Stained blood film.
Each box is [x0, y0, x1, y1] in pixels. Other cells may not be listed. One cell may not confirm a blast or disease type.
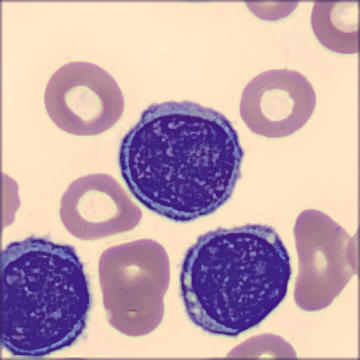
3 cells are marked: mantle cell lymphoma cell (3).
Mantle cell lymphoma cell: [2, 227, 80, 345]
Mantle cell lymphoma cell: [119, 97, 245, 223]
Mantle cell lymphoma cell: [179, 222, 291, 337]